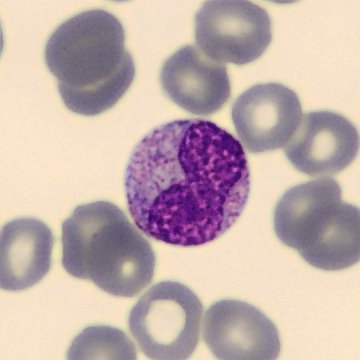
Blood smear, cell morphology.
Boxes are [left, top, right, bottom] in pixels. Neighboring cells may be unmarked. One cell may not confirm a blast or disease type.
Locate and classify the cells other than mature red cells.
Metamyelocyte: [121, 115, 255, 251]